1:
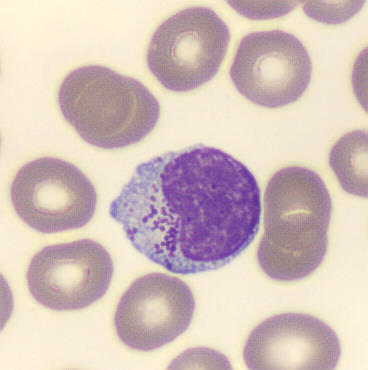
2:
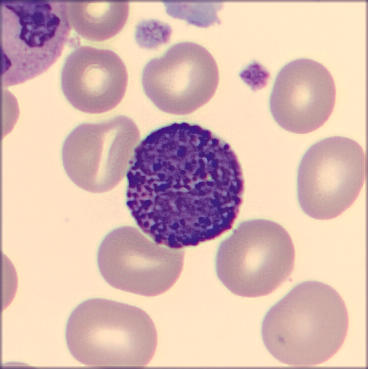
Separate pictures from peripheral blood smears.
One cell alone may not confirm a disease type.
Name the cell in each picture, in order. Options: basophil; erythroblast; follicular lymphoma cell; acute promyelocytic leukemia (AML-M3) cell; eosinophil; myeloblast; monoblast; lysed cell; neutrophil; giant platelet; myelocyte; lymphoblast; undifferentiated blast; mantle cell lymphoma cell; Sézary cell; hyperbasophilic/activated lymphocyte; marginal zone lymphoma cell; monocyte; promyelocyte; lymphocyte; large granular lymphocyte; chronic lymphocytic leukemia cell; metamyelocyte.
1: large granular lymphocyte
2: basophil